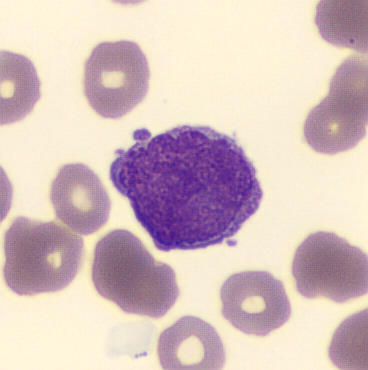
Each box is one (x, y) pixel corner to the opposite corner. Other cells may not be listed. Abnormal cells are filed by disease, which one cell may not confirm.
Microscope photo of a blood film.
Acute promyelocytic leukemia (AML-M3) cell: (109, 121) to (264, 253)